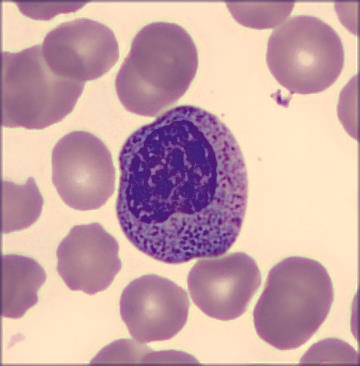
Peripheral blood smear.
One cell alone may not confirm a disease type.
Cell type: myelocyte.